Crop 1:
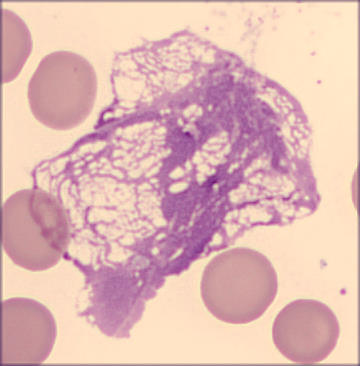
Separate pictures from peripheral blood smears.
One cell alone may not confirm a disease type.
Lysed cell.
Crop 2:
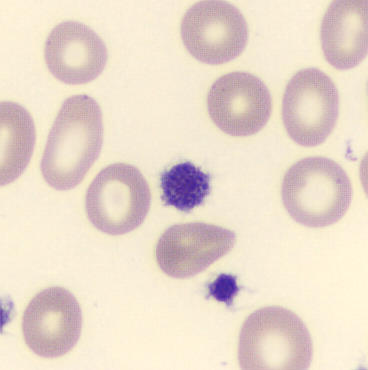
Giant platelet.
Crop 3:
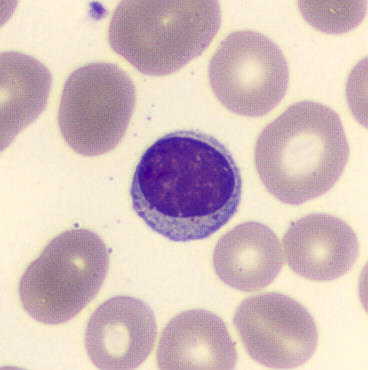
Lymphocyte.
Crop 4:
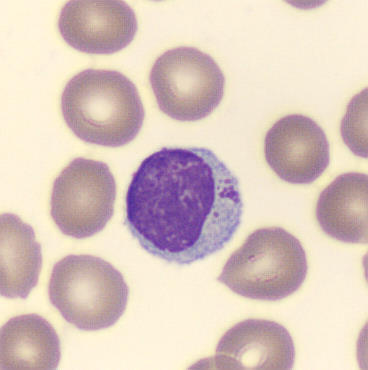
Large granular lymphocyte.
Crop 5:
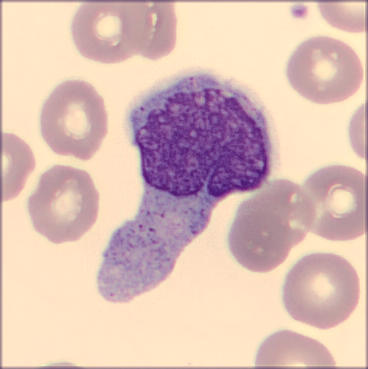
Monocyte.
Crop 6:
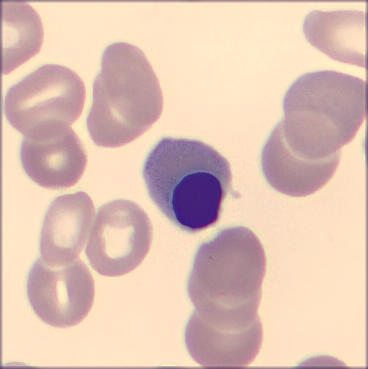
Erythroblast.
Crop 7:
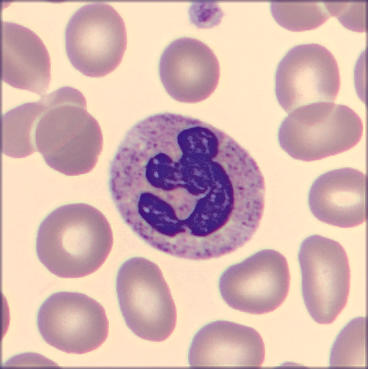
Neutrophil.
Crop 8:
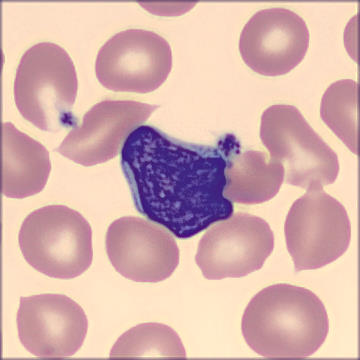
Chronic lymphocytic leukemia cell.